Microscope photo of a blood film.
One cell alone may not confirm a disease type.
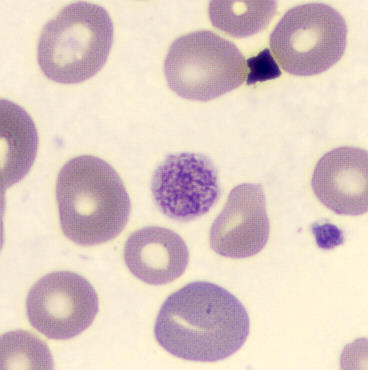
The cell is a giant platelet.